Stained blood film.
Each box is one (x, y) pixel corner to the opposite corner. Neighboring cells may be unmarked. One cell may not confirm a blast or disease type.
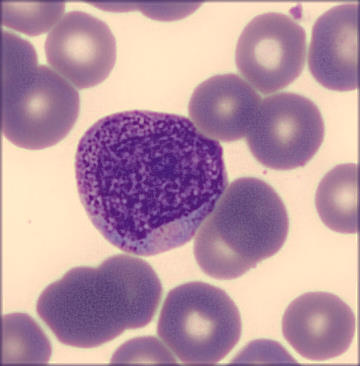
(73, 108) to (226, 257): myelocyte